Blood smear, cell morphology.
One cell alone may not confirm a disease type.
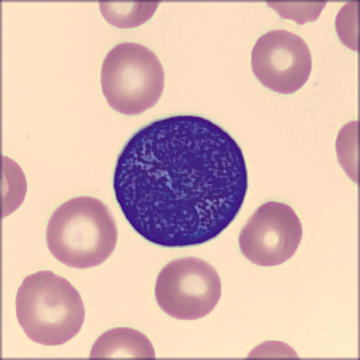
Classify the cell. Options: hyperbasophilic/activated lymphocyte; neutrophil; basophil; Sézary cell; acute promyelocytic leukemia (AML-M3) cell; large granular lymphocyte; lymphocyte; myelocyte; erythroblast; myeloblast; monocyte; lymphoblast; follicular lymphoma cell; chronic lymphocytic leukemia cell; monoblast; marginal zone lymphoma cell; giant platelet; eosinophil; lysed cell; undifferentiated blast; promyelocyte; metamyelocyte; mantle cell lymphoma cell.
Acute promyelocytic leukemia (AML-M3) cell.